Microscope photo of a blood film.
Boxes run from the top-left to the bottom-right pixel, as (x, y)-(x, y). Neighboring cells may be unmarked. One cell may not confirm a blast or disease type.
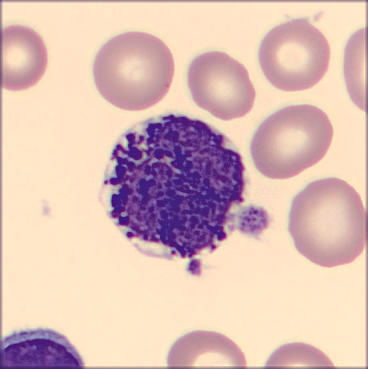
(98, 111)-(246, 261): basophil